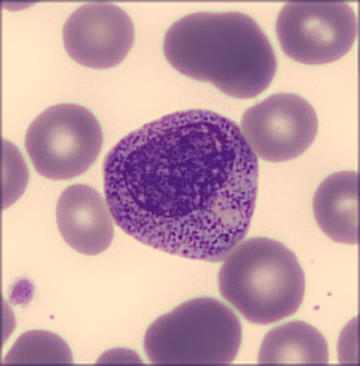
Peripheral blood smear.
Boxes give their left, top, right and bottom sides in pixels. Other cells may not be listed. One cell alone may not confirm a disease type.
Promyelocyte: left=101, top=108, right=260, bottom=262